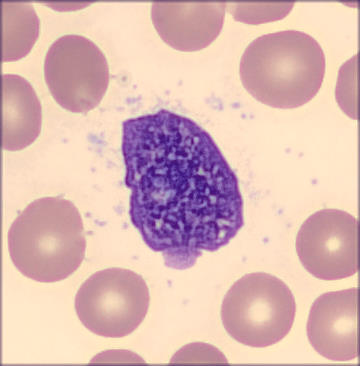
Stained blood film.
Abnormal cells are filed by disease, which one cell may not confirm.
Classified as a lysed cell.